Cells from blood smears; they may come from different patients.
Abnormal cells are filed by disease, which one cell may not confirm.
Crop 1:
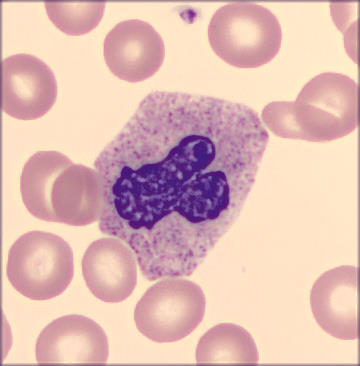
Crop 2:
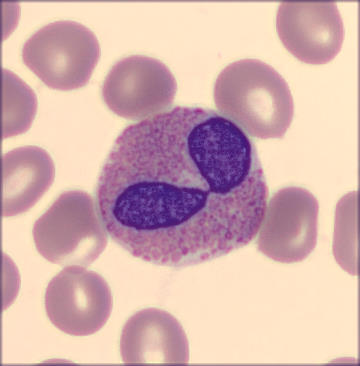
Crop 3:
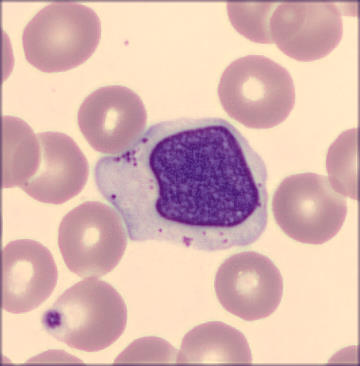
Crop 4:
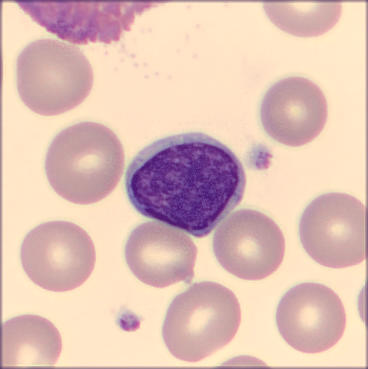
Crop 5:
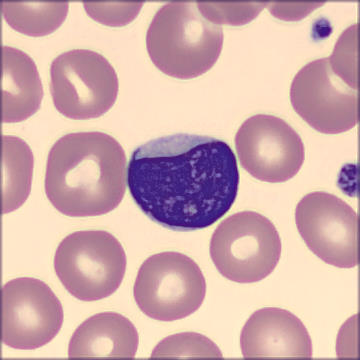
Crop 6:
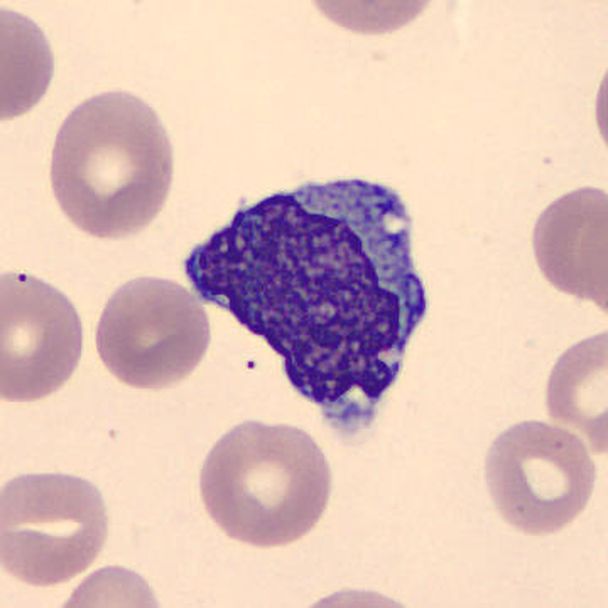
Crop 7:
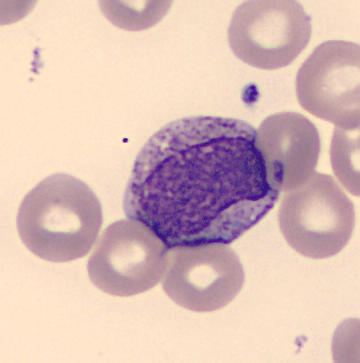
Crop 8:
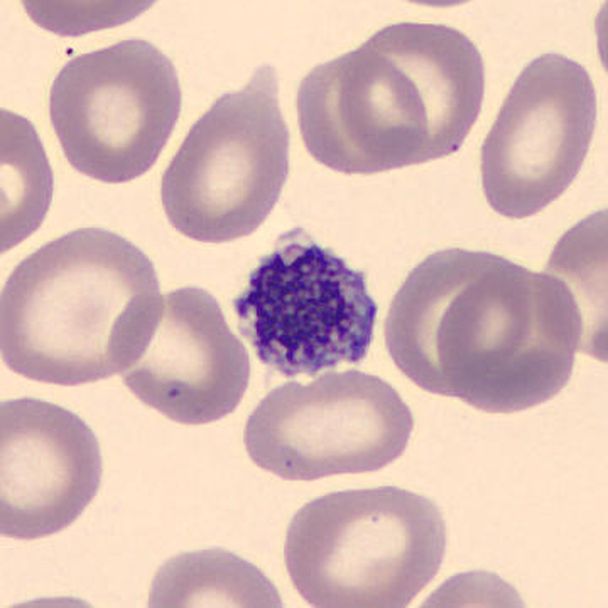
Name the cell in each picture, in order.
Crop 1: neutrophil
Crop 2: eosinophil
Crop 3: large granular lymphocyte
Crop 4: chronic lymphocytic leukemia cell
Crop 5: chronic lymphocytic leukemia cell
Crop 6: lymphocyte
Crop 7: myelocyte
Crop 8: giant platelet